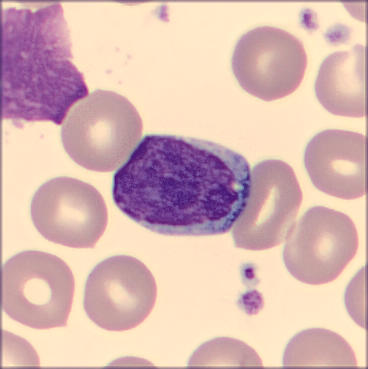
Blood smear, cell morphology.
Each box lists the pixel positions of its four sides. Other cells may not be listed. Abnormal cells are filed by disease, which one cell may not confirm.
left=0, top=0, right=84, bottom=123: lysed cell
left=111, top=132, right=249, bottom=240: chronic lymphocytic leukemia cell